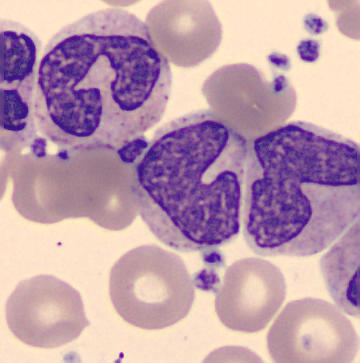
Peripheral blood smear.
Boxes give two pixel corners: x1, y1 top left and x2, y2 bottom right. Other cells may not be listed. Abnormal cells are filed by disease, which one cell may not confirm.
3 cells are marked: metamyelocyte (3).
x1=36 y1=7 x2=170 y2=150: metamyelocyte
x1=133 y1=110 x2=247 y2=252: metamyelocyte
x1=242 y1=120 x2=357 y2=256: metamyelocyte